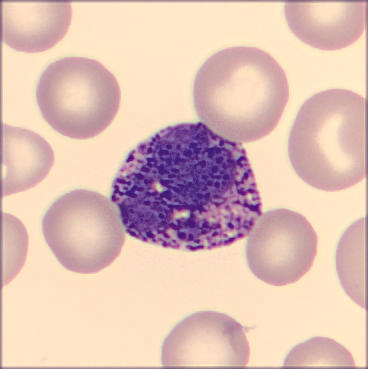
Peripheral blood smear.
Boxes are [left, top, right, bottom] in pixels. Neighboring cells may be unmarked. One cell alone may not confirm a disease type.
Basophil: [108, 119, 262, 254]